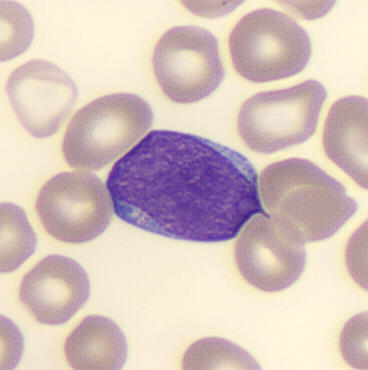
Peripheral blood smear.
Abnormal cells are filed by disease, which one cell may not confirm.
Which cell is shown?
The cell is an undifferentiated blast.